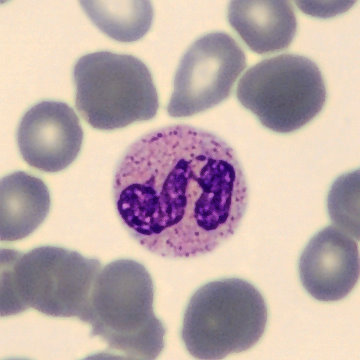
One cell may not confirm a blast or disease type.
Peripheral blood smear.
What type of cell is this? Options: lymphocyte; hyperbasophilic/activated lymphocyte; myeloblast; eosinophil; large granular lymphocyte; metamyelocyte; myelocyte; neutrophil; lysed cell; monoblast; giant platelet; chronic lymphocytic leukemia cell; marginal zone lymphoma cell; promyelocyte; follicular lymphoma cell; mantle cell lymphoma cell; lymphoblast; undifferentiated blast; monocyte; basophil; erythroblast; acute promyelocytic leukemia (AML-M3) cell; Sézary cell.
This is a neutrophil.